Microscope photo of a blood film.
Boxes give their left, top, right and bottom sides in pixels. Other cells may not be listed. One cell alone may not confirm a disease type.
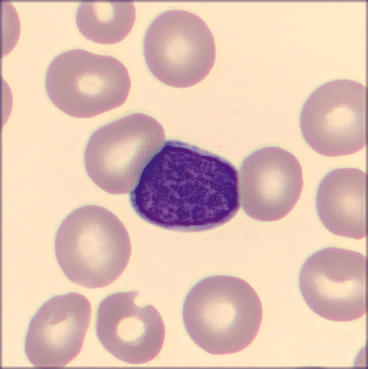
Chronic lymphocytic leukemia cell: left=132, top=136, right=242, bottom=232